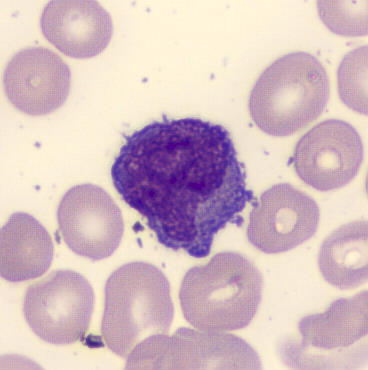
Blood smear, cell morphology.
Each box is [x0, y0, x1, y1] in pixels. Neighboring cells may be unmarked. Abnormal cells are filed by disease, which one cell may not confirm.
Lymphoblast: [108, 112, 249, 258]